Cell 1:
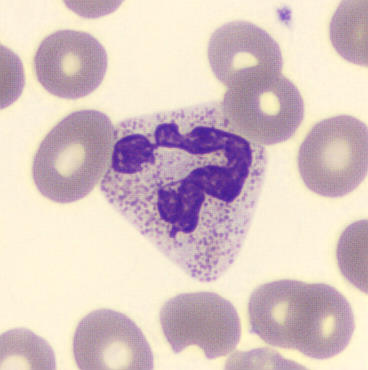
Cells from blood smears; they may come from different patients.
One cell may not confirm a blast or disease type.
Neutrophil.
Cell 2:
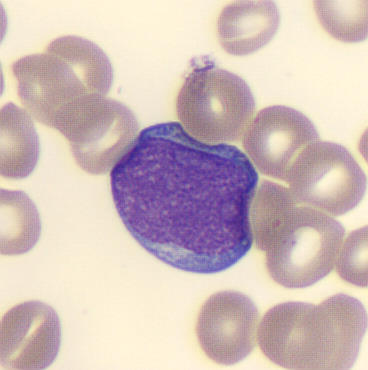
Undifferentiated blast.
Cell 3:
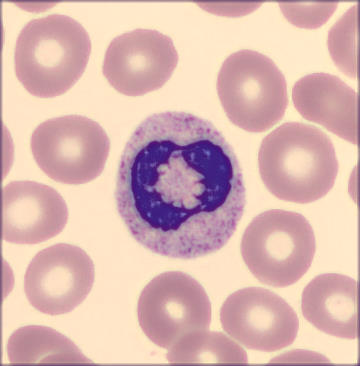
Neutrophil.
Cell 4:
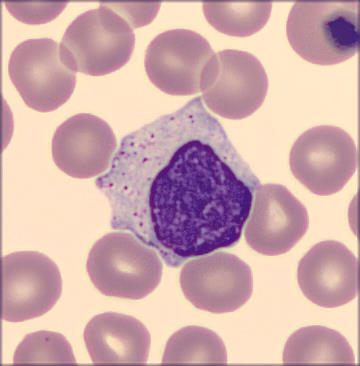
Large granular lymphocyte.
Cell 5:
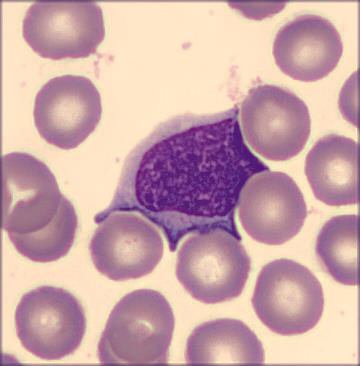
Hyperbasophilic/activated lymphocyte.
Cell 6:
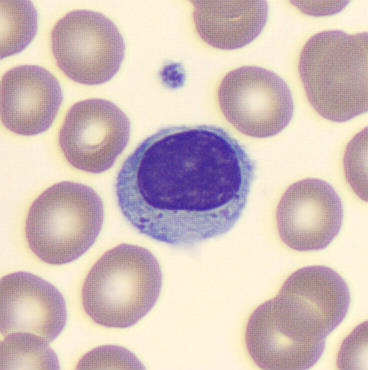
Large granular lymphocyte.